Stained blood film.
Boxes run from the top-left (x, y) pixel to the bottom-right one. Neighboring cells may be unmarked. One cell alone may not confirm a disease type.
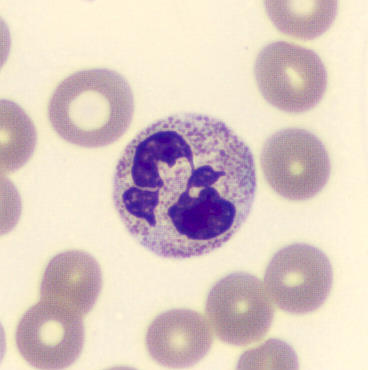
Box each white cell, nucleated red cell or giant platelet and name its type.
Neutrophil: (112, 107) to (259, 259)